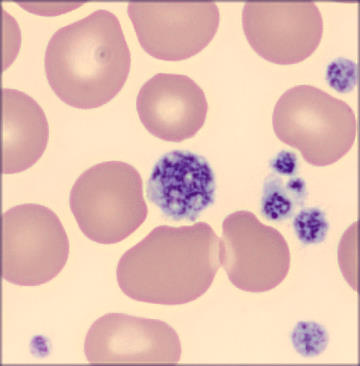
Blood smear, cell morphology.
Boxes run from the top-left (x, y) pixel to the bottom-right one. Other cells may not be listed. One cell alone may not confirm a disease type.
(147, 150) to (218, 221): giant platelet